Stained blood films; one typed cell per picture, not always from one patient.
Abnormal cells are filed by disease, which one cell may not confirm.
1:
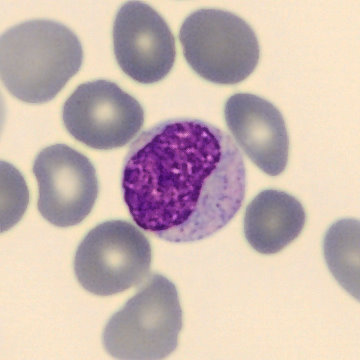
Myelocyte.
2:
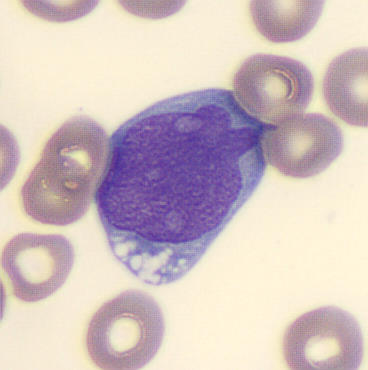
Myeloblast.
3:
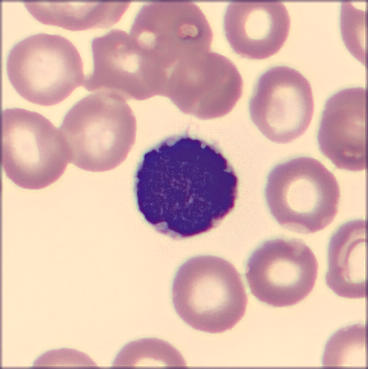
Basophil.
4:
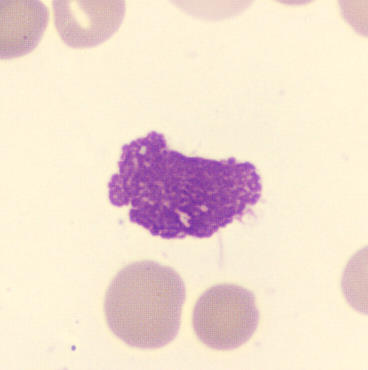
Lysed cell.
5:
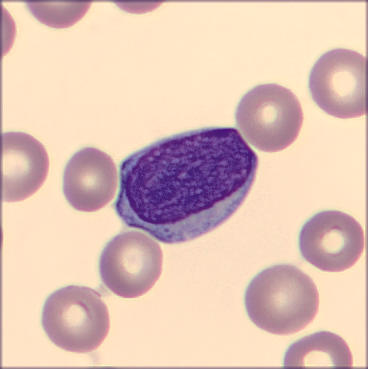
Lymphocyte.
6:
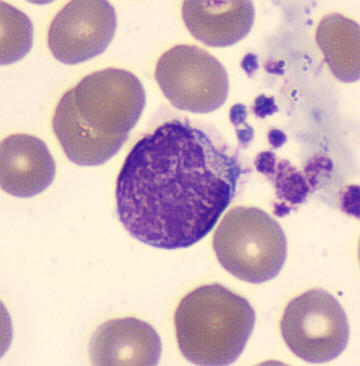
Mantle cell lymphoma cell.